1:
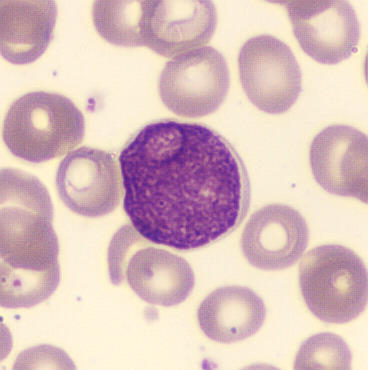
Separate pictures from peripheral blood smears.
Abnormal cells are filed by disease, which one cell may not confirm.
Lymphoblast.
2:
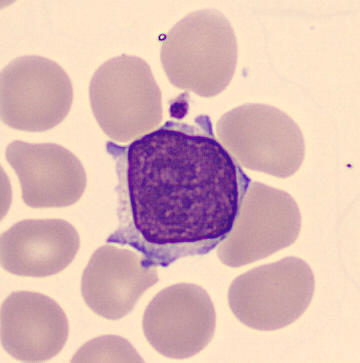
Marginal zone lymphoma cell.